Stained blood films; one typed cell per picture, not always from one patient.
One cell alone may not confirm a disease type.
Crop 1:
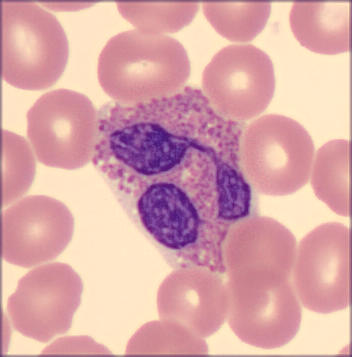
Eosinophil.
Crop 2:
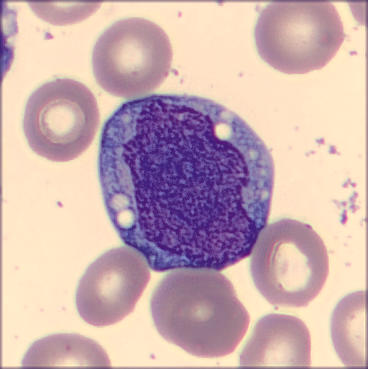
Monoblast.